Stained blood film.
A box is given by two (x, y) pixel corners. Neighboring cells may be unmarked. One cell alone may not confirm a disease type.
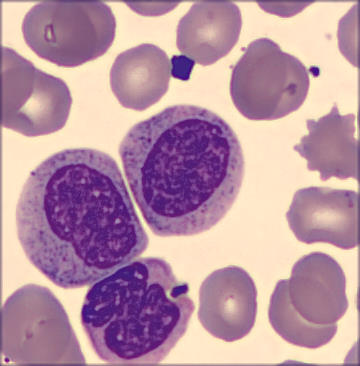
Myelocyte: (10, 143)-(152, 292)
Neutrophil: (72, 257)-(207, 344)
Myelocyte: (118, 102)-(246, 239)
3 cells are marked: myelocyte (2) and neutrophil (1).